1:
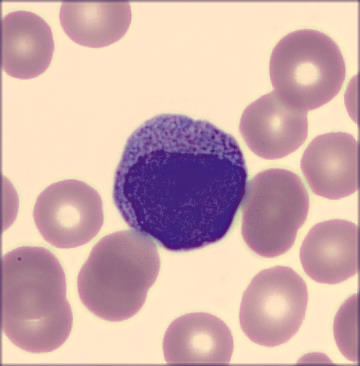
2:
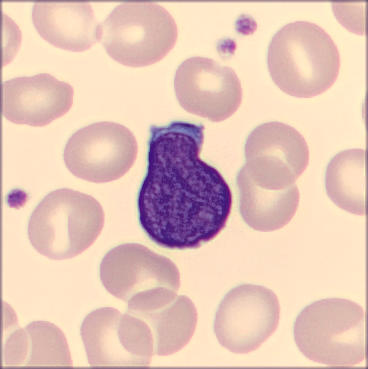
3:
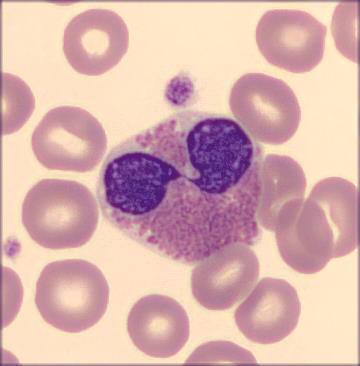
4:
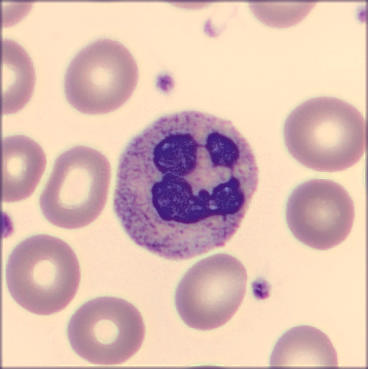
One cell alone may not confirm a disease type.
Cells from blood smears; they may come from different patients.
1: acute promyelocytic leukemia (AML-M3) cell
2: Sézary cell
3: eosinophil
4: neutrophil